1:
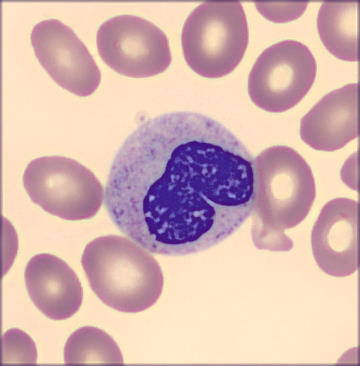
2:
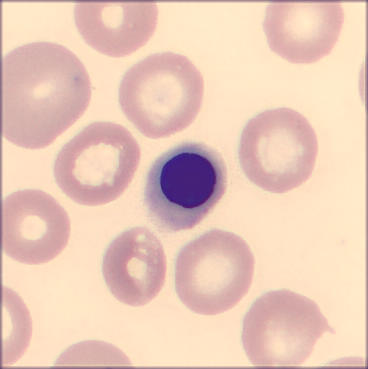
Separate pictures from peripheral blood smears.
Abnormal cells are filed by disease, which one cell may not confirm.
1: metamyelocyte
2: erythroblast